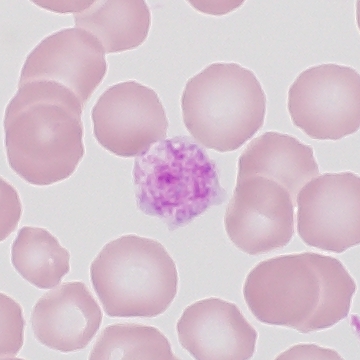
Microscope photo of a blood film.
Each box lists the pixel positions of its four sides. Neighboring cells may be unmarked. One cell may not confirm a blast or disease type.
left=130, top=133, right=222, bottom=230: giant platelet